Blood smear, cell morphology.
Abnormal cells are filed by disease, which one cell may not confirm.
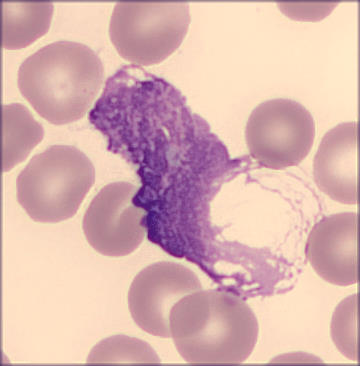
Lysed cell.